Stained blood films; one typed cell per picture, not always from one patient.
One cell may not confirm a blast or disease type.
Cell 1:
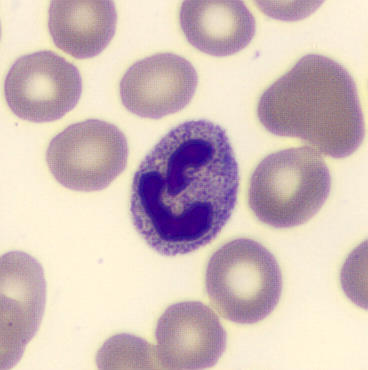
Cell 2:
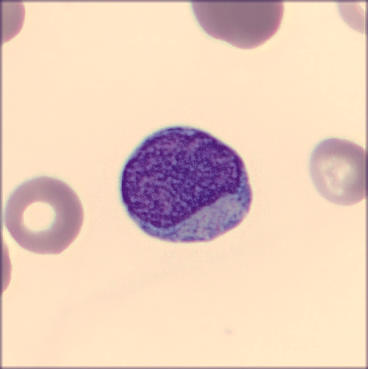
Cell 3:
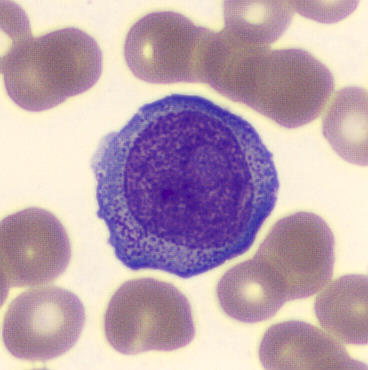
Cell 1: neutrophil
Cell 2: lymphocyte
Cell 3: monoblast